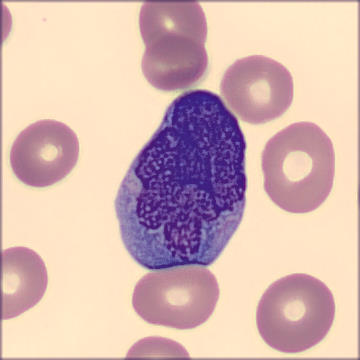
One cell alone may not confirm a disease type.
Blood smear, cell morphology.
Cell type: acute promyelocytic leukemia (AML-M3) cell.